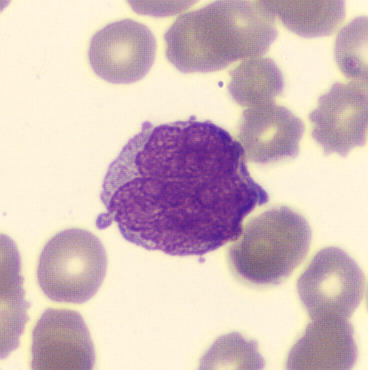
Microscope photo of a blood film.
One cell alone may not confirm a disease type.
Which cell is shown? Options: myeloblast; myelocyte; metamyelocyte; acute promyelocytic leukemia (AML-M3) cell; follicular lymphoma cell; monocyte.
Acute promyelocytic leukemia (AML-M3) cell.